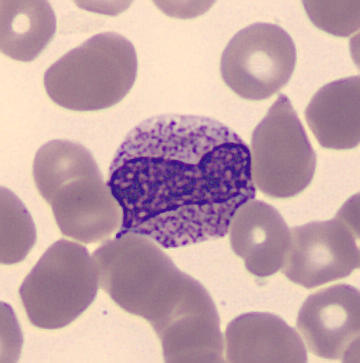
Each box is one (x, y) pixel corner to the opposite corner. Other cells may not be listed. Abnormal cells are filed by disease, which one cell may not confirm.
Peripheral blood smear.
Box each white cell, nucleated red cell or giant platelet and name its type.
Metamyelocyte: (106, 110) to (256, 249)